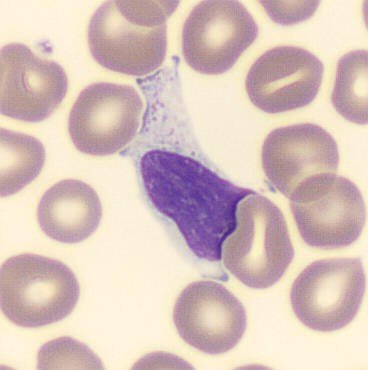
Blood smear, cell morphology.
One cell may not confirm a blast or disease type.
The cell is a large granular lymphocyte.